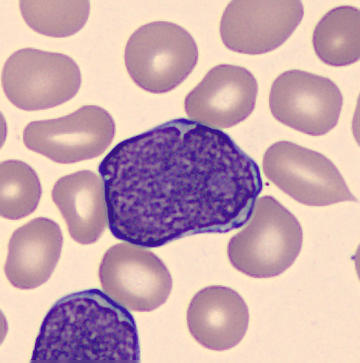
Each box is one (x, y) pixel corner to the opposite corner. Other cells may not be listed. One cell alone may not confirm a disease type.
Blood smear, cell morphology.
Lymphoblast: (14, 297) to (154, 361)
Lymphoblast: (96, 115) to (260, 250)